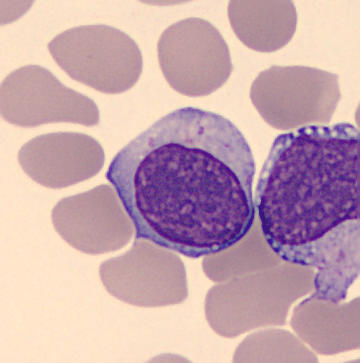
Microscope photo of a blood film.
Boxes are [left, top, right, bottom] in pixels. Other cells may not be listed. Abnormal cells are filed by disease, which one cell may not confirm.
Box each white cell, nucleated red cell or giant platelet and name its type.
Hyperbasophilic/activated lymphocyte: [108, 107, 256, 260]
Myelocyte: [257, 93, 356, 289]